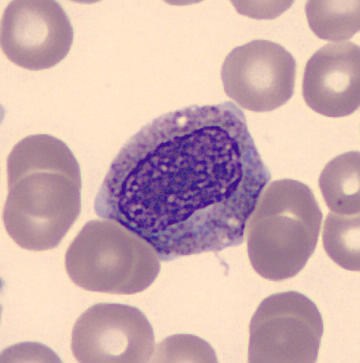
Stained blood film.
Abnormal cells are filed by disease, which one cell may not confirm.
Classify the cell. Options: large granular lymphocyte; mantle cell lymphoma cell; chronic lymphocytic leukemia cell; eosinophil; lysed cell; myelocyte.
Myelocyte.